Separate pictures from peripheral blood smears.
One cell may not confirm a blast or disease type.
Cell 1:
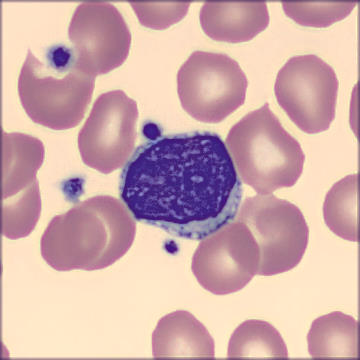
Chronic lymphocytic leukemia cell.
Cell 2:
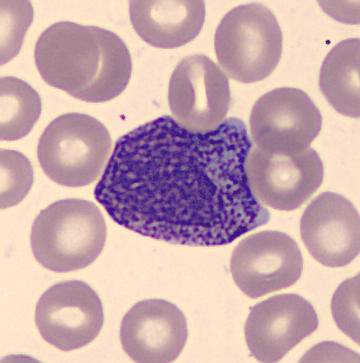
Promyelocyte.
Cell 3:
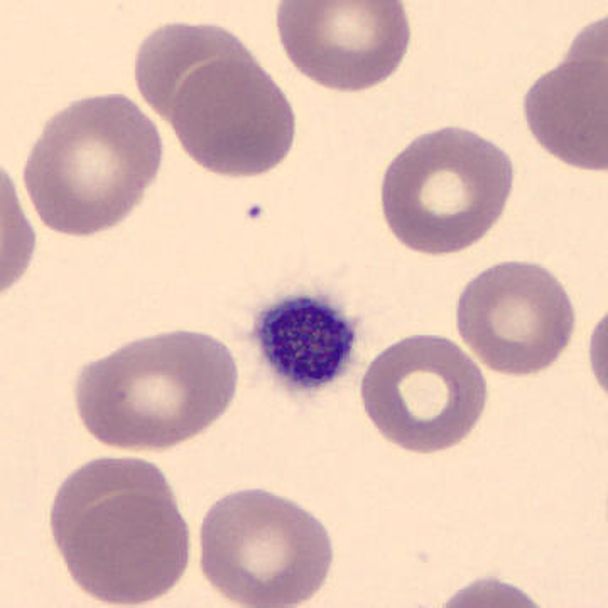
Giant platelet.
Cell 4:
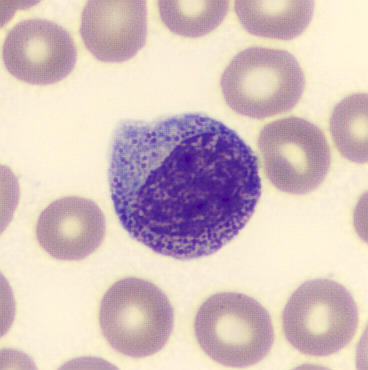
Promyelocyte.
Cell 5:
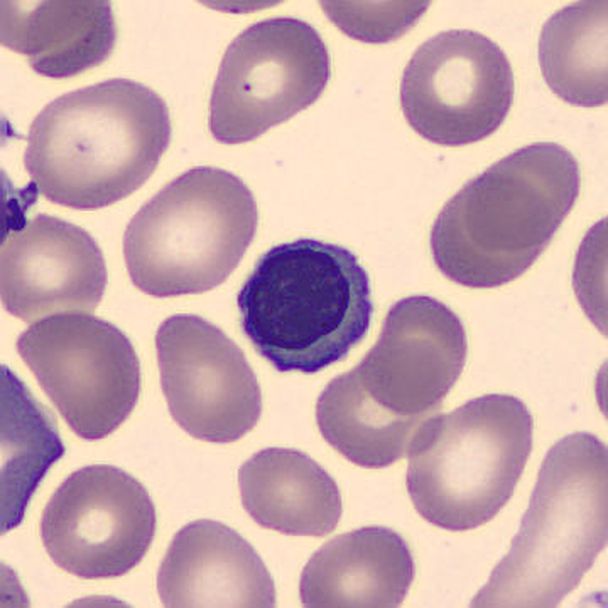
Erythroblast.
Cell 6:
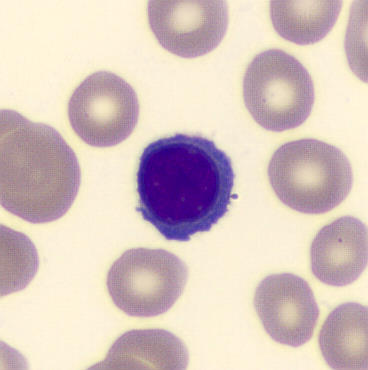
Lymphocyte.
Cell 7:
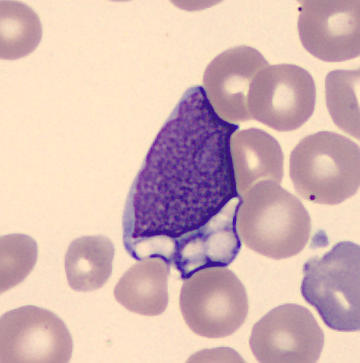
Myeloblast.
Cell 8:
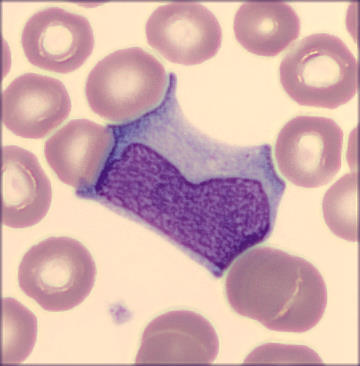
Hyperbasophilic/activated lymphocyte.